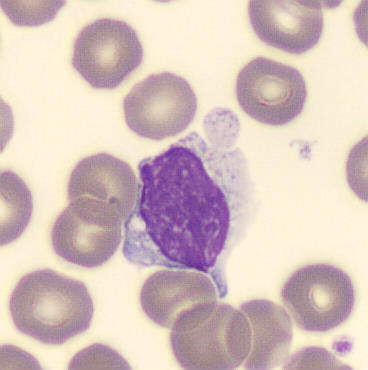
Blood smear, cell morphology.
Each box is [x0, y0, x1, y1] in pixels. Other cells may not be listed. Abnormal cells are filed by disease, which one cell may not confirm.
[124, 129, 255, 276]: large granular lymphocyte